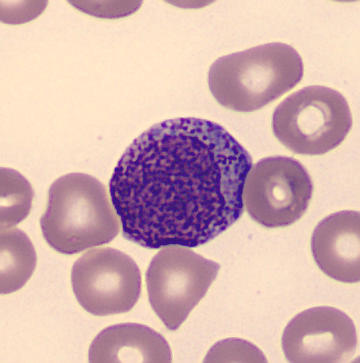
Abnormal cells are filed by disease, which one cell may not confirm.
Peripheral blood smear.
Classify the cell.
Promyelocyte.